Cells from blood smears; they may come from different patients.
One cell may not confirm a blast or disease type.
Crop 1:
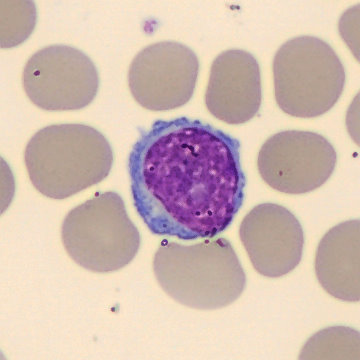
Lymphocyte.
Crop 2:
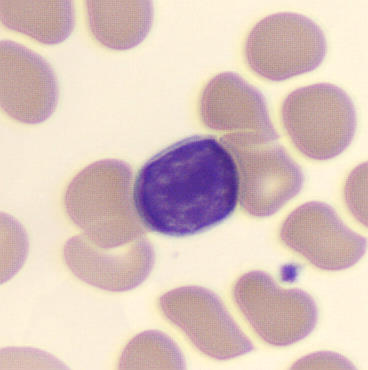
Chronic lymphocytic leukemia cell.
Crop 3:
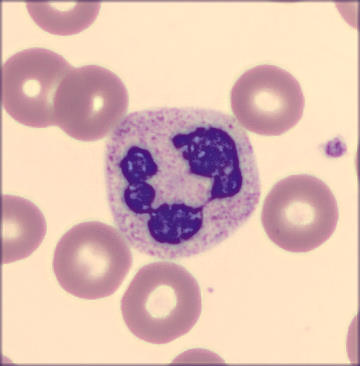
Neutrophil.